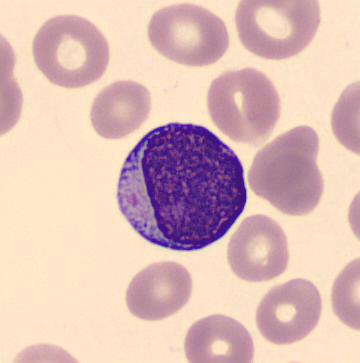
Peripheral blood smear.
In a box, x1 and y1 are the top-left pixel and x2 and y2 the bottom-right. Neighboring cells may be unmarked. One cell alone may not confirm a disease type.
x1=114 y1=120 x2=247 y2=254: lymphocyte